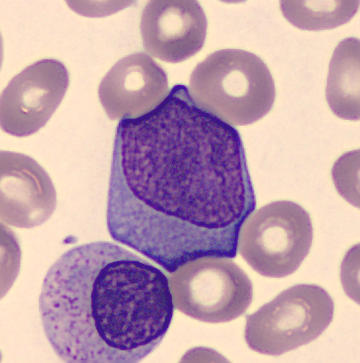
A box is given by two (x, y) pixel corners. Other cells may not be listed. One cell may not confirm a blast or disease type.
Microscope photo of a blood film.
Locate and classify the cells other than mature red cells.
Myelocyte: (25, 235)-(179, 346)
Myeloblast: (103, 83)-(256, 271)